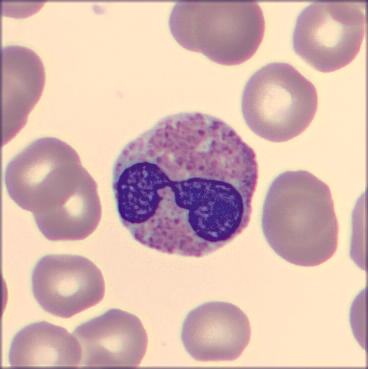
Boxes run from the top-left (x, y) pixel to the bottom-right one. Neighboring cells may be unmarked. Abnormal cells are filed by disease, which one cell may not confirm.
Blood smear, cell morphology.
Eosinophil: (110, 108) to (260, 258)